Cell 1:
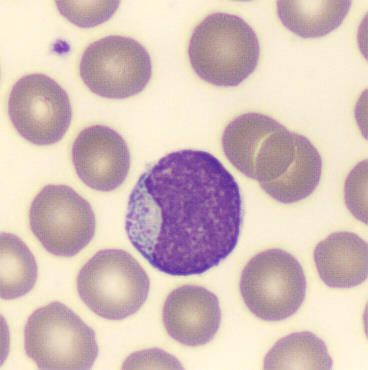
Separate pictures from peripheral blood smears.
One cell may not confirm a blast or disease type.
Large granular lymphocyte.
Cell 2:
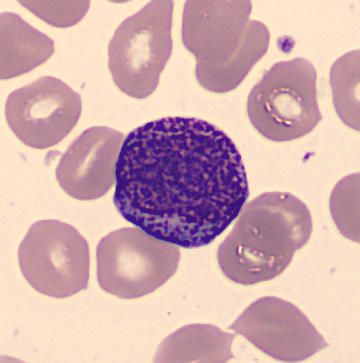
Large granular lymphocyte.
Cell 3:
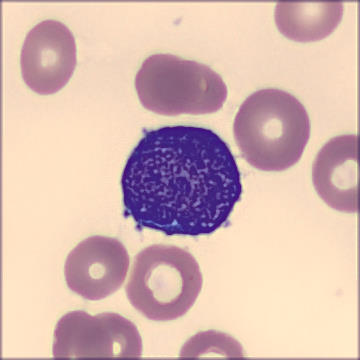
Undifferentiated blast.